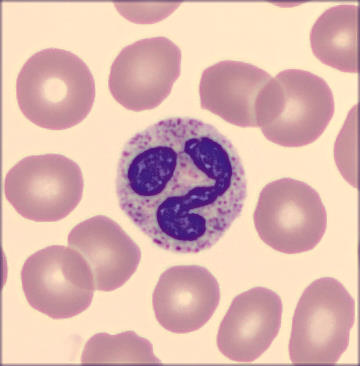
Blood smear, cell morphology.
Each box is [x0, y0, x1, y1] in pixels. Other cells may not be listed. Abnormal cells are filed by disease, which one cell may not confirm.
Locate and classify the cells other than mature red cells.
Neutrophil: [113, 115, 249, 256]